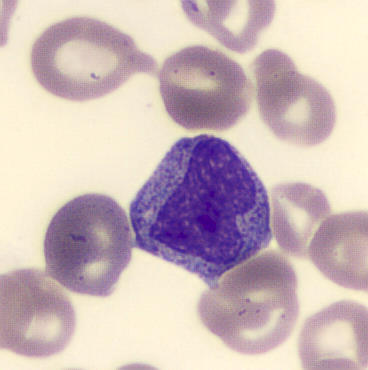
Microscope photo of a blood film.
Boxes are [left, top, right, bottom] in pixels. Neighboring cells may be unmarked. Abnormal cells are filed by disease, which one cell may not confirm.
Metamyelocyte: [125, 133, 273, 282]